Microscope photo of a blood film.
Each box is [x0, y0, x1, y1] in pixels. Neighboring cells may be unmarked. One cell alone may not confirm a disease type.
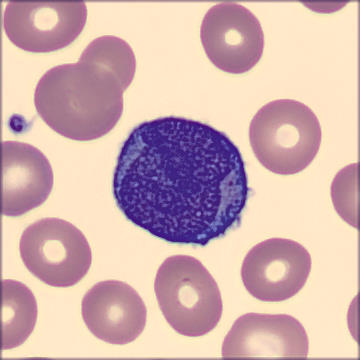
Acute promyelocytic leukemia (AML-M3) cell: [111, 114, 252, 248]